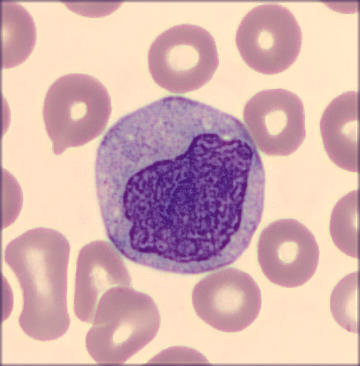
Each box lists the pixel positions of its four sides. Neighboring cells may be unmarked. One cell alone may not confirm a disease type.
Stained blood film.
left=91, top=94, right=268, bottom=276: monocyte